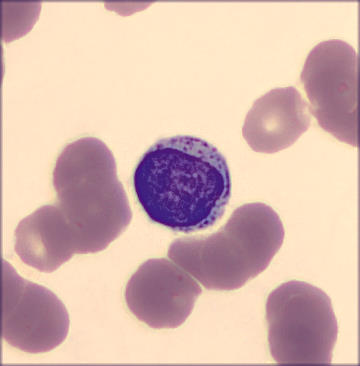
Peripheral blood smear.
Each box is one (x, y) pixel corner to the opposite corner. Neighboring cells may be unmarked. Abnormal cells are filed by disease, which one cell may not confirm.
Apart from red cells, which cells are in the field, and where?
Large granular lymphocyte: (131, 132) to (232, 233)